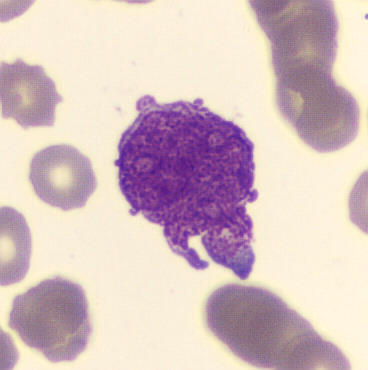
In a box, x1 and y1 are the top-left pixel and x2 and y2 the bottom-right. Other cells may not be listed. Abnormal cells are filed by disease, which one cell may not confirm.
Stained blood film.
x1=114 y1=95 x2=260 y2=279: acute promyelocytic leukemia (AML-M3) cell